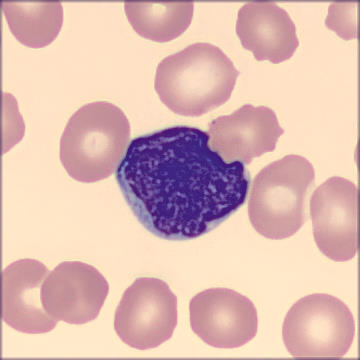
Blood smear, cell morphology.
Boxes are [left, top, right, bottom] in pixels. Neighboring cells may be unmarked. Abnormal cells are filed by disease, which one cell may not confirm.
Undifferentiated blast: [115, 122, 249, 244]